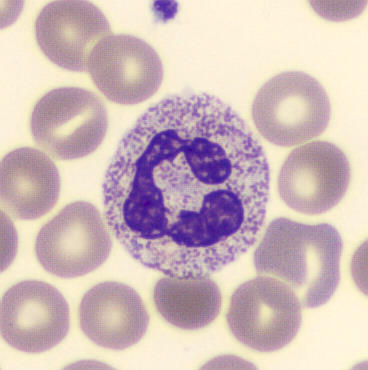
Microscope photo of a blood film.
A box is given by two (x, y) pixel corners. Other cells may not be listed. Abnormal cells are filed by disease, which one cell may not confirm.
Neutrophil: (98, 87)-(273, 279)